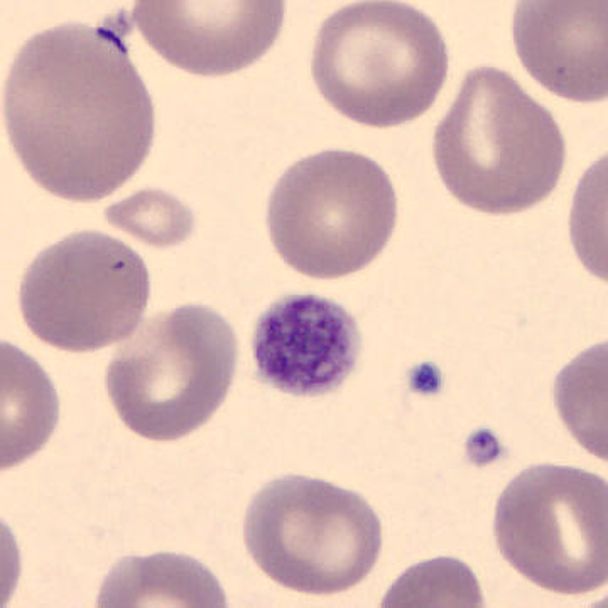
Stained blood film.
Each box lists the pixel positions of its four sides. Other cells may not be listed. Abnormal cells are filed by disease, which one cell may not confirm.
Giant platelet: left=243, top=305, right=399, bottom=389